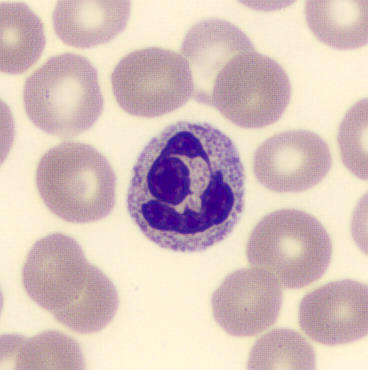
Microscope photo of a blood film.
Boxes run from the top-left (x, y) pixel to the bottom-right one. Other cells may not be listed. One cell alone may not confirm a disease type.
Neutrophil: (125, 118) to (248, 255)